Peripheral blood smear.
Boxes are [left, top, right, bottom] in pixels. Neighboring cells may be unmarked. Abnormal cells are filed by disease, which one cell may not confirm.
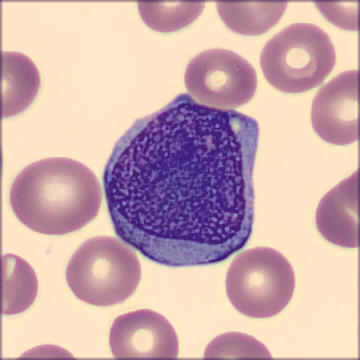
[101, 94, 261, 269]: acute promyelocytic leukemia (AML-M3) cell